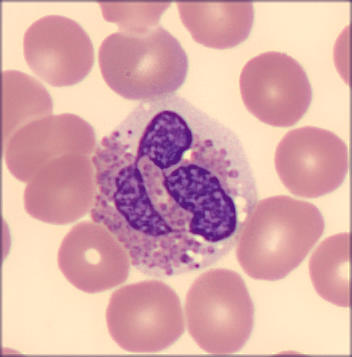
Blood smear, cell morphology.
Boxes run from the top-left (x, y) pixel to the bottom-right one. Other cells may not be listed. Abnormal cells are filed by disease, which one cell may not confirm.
(89, 93) to (257, 278): eosinophil